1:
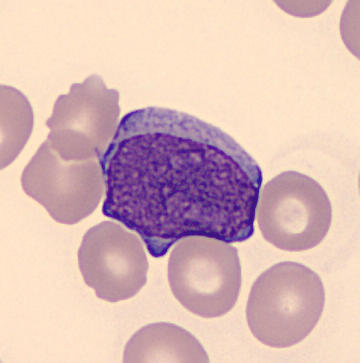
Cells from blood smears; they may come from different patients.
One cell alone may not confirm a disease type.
Myeloblast.
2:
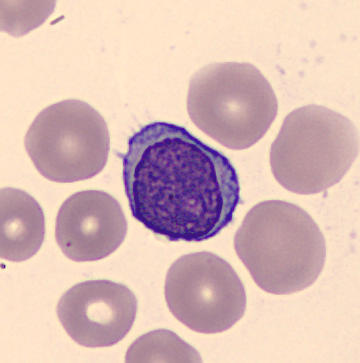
Chronic lymphocytic leukemia cell.